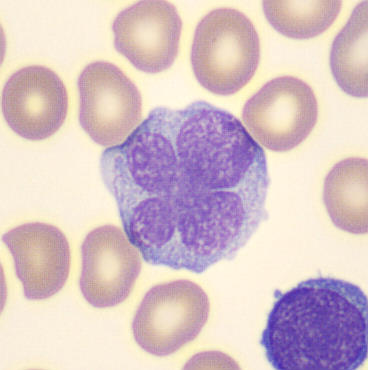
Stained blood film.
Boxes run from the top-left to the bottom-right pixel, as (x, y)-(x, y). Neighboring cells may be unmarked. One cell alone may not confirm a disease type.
Monocyte: (96, 97)-(277, 277)
Lymphocyte: (221, 271)-(354, 370)